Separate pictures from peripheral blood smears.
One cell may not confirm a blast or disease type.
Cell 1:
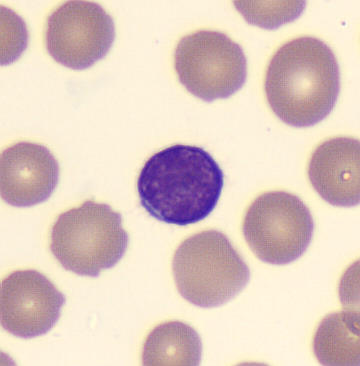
Lymphocyte.
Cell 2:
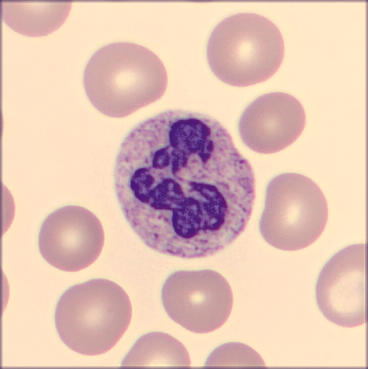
Neutrophil.